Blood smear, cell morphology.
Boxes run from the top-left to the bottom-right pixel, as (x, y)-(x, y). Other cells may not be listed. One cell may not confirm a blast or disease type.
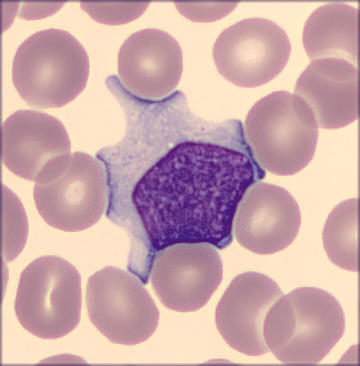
Hyperbasophilic/activated lymphocyte: (96, 92)-(258, 256)